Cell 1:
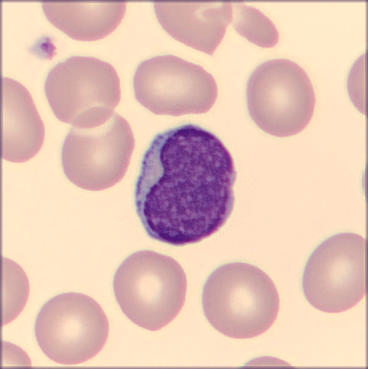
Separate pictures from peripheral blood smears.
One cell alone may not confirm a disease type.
Lymphocyte.
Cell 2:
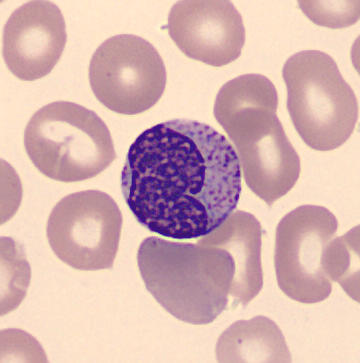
Metamyelocyte.
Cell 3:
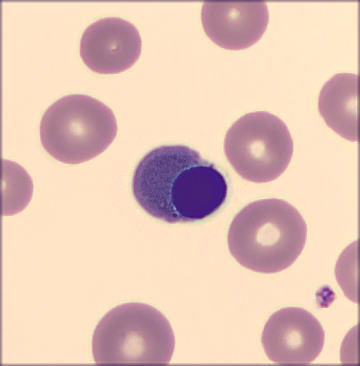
Erythroblast.
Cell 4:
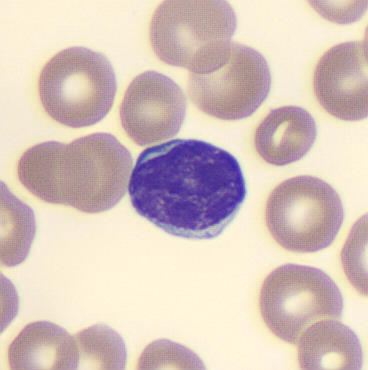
Chronic lymphocytic leukemia cell.
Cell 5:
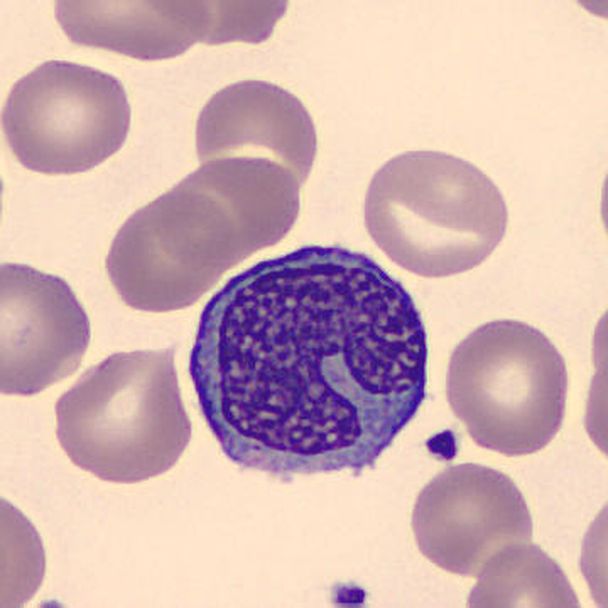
Monocyte.
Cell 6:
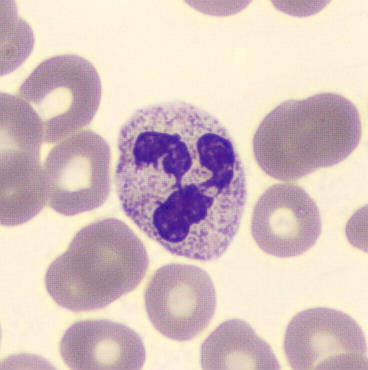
Neutrophil.